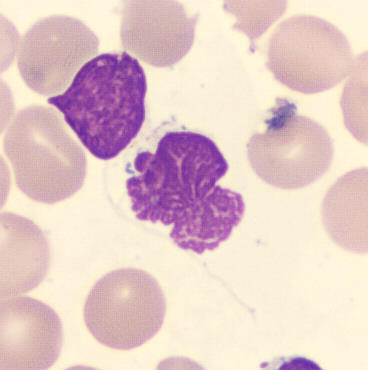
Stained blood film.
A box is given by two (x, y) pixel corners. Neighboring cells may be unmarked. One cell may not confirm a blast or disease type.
(51, 50)-(148, 158): lysed cell
(124, 126)-(245, 254): lysed cell